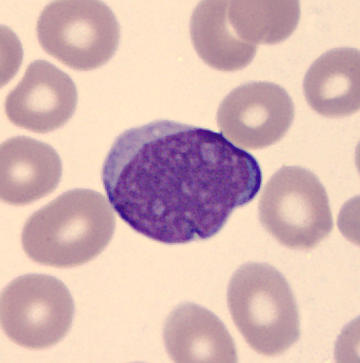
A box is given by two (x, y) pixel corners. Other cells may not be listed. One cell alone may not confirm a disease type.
Stained blood film.
(99, 115)-(258, 247): lymphoblast